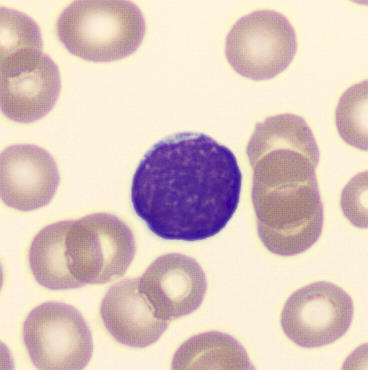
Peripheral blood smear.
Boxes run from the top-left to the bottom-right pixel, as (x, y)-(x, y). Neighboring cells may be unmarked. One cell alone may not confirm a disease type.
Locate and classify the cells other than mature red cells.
Mantle cell lymphoma cell: (128, 127)-(245, 243)